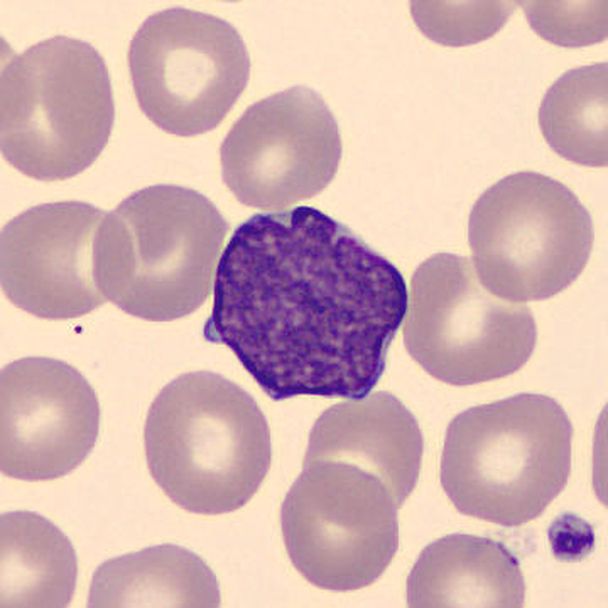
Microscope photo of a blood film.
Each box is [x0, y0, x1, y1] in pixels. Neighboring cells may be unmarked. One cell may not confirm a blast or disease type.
Follicular lymphoma cell: [205, 204, 409, 404]